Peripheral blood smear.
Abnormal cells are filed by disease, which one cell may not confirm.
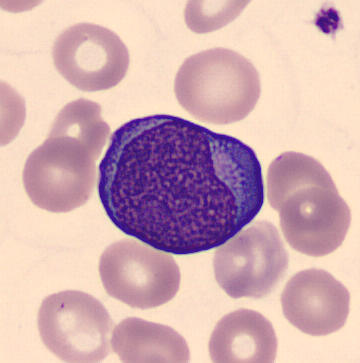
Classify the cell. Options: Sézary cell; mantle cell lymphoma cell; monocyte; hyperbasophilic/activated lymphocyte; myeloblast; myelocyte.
The cell is a myeloblast.